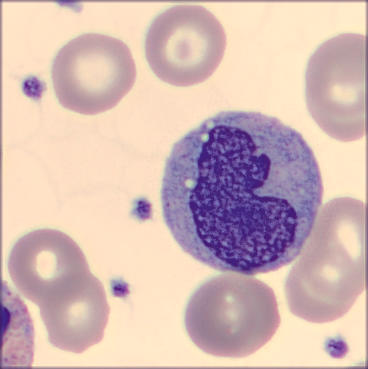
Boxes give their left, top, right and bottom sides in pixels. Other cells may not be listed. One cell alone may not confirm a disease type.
Blood smear, cell morphology.
left=159, top=106, right=323, bottom=276: monocyte